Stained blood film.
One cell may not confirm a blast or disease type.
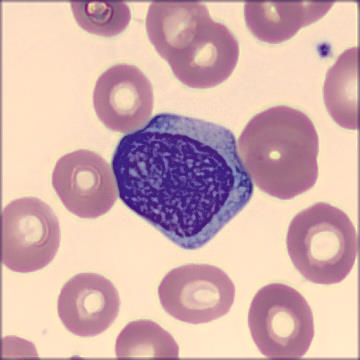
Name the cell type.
Undifferentiated blast.